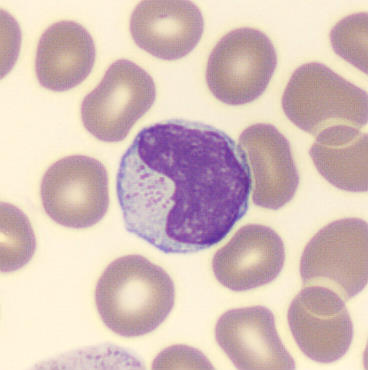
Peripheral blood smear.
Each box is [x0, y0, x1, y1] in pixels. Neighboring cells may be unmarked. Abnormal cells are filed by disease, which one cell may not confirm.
Large granular lymphocyte: [11, 341, 158, 370]
Large granular lymphocyte: [111, 117, 251, 257]